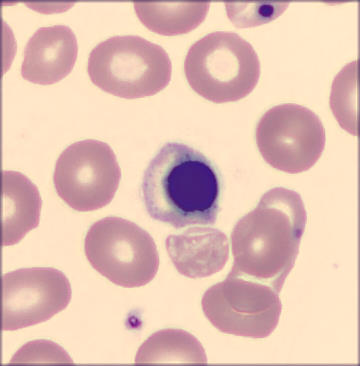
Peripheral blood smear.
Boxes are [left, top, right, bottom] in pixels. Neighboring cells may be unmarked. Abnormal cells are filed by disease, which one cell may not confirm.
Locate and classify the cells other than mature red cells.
Erythroblast: [140, 140, 222, 227]